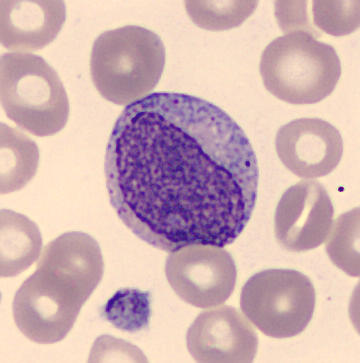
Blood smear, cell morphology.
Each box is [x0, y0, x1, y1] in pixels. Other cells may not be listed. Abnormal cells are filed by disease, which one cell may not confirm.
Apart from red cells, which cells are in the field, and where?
Promyelocyte: [101, 89, 259, 253]